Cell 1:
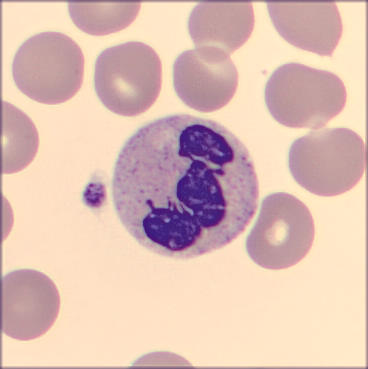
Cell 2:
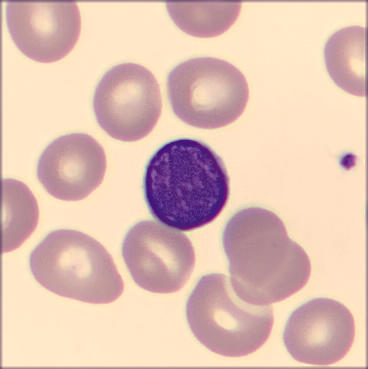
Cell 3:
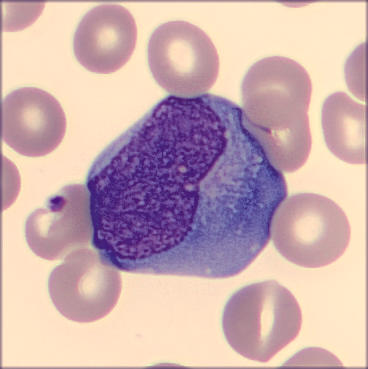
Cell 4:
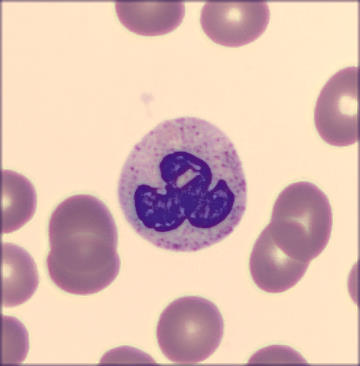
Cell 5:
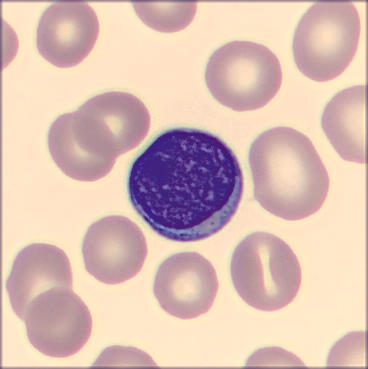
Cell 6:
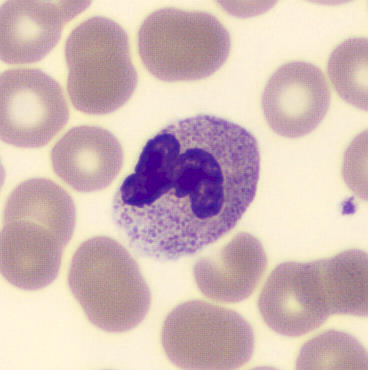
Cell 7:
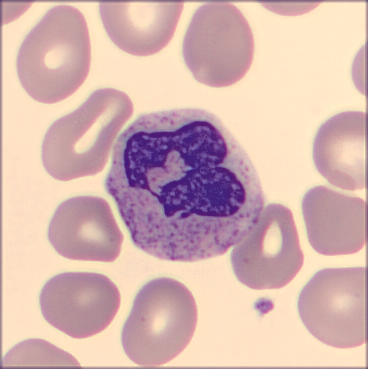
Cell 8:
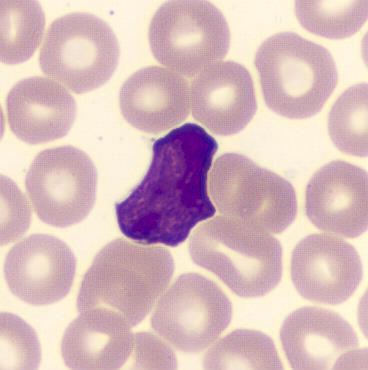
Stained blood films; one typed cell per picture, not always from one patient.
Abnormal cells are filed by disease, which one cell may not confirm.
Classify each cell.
Cell 1: neutrophil
Cell 2: lymphocyte
Cell 3: hyperbasophilic/activated lymphocyte
Cell 4: neutrophil
Cell 5: chronic lymphocytic leukemia cell
Cell 6: neutrophil
Cell 7: neutrophil
Cell 8: follicular lymphoma cell